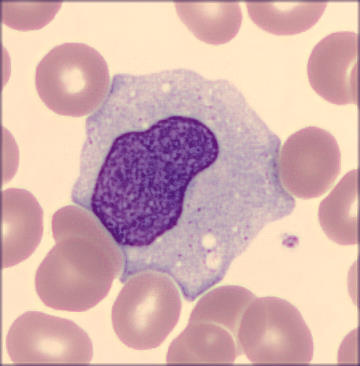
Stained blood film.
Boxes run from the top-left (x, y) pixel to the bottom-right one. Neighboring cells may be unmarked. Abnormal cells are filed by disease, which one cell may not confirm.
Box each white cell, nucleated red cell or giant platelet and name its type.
Monocyte: (76, 64) to (290, 303)